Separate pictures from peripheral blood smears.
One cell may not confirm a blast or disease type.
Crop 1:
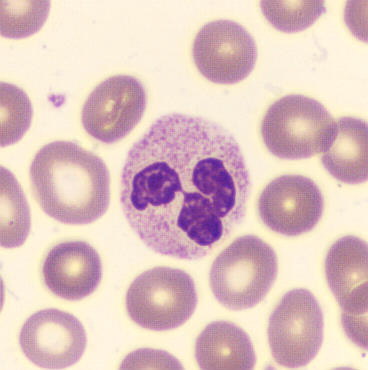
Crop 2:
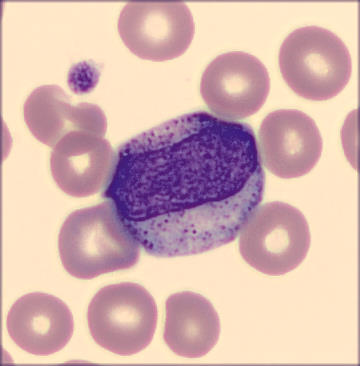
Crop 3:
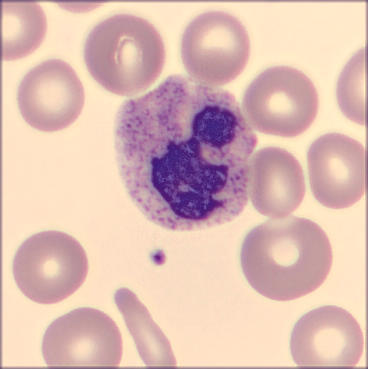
Crop 1: neutrophil
Crop 2: metamyelocyte
Crop 3: neutrophil